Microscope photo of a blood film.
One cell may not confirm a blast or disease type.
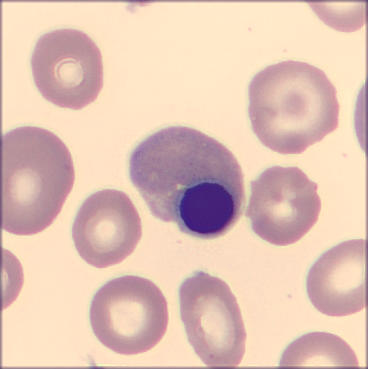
This is an erythroblast.